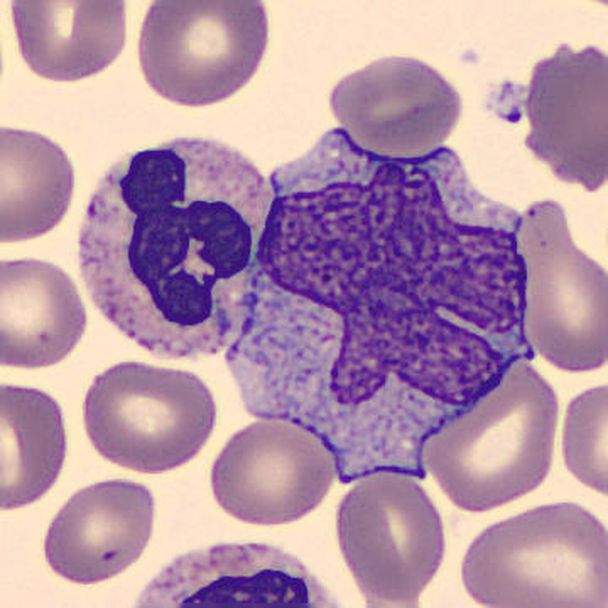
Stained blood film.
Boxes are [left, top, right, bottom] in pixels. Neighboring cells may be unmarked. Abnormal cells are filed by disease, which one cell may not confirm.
Neutrophil: [75, 134, 276, 361]
Monocyte: [231, 129, 524, 483]